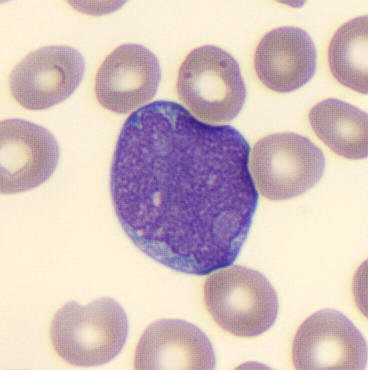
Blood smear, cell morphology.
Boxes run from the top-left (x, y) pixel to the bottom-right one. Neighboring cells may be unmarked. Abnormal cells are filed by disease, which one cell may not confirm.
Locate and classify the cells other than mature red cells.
Myeloblast: (105, 99) to (261, 278)